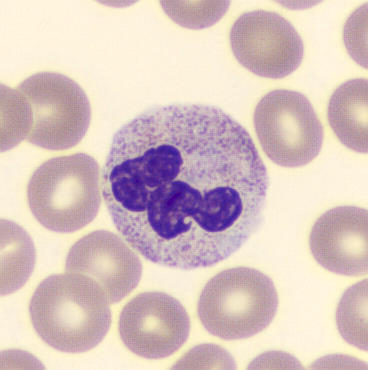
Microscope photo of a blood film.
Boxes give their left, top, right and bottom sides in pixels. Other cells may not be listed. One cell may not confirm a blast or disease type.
Neutrophil: left=101, top=100, right=270, bottom=273